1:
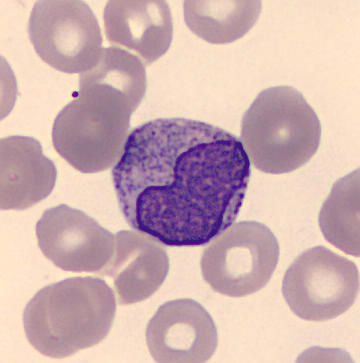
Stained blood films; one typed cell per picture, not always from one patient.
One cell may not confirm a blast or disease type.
Metamyelocyte.
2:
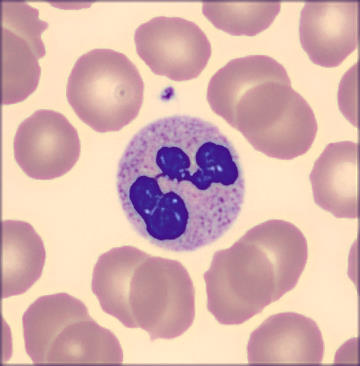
Neutrophil.
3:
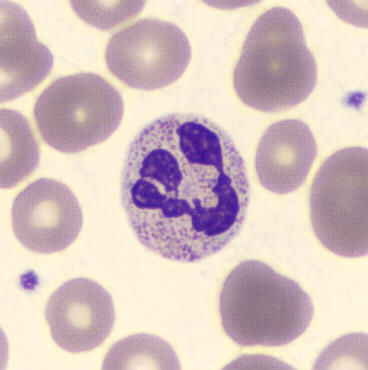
Neutrophil.
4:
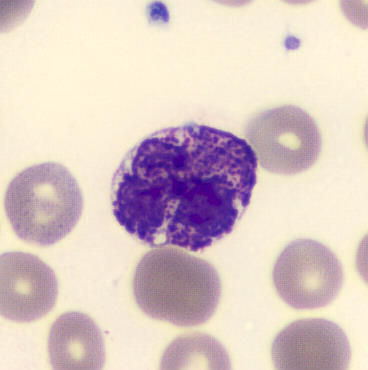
Basophil.